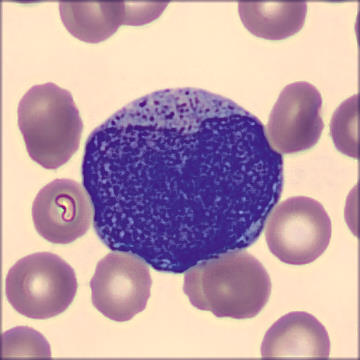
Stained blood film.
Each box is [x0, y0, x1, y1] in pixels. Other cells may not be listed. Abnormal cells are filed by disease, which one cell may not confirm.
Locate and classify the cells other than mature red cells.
Acute promyelocytic leukemia (AML-M3) cell: [81, 83, 282, 275]